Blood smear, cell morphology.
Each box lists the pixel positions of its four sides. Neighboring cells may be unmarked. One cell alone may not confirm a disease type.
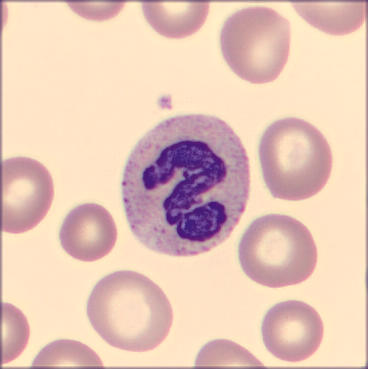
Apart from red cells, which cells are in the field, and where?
Neutrophil: left=119, top=113, right=253, bottom=260